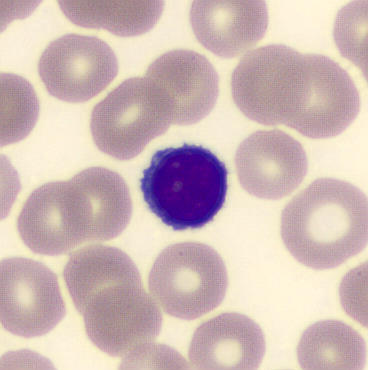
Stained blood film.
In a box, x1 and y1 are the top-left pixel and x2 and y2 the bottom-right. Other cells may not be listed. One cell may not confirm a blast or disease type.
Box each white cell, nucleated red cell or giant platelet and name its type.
Lymphocyte: x1=138 y1=139 x2=231 y2=231